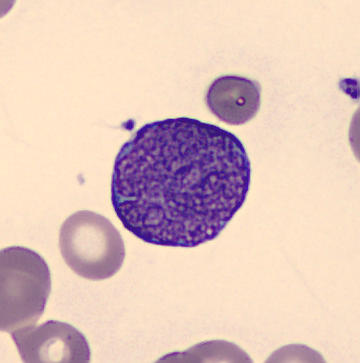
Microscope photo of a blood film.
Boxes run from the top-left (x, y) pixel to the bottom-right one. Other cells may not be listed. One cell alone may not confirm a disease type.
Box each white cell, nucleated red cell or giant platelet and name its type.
Lymphoblast: (108, 115) to (252, 250)